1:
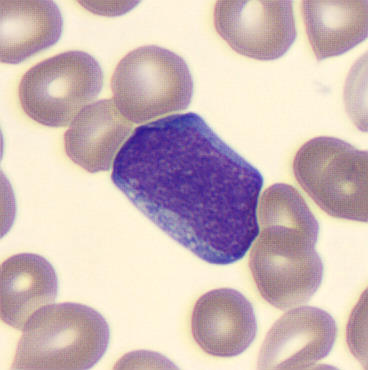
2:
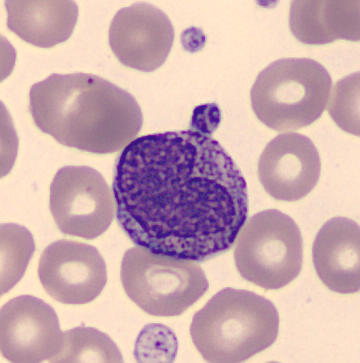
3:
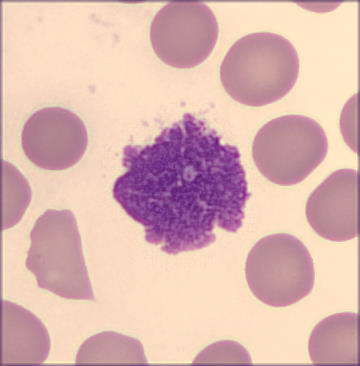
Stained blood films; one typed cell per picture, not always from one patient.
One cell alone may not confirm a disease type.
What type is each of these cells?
1: myeloblast
2: metamyelocyte
3: lysed cell